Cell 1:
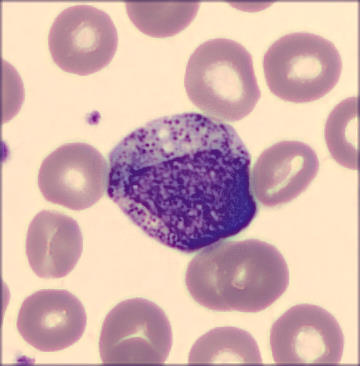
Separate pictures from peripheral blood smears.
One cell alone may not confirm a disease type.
Myelocyte.
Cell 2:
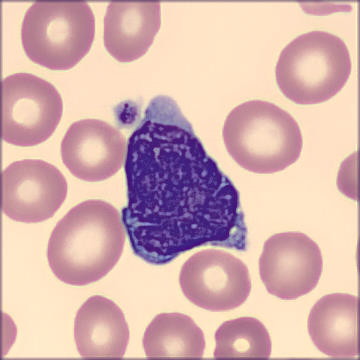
Undifferentiated blast.